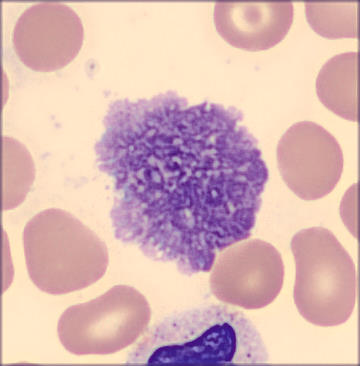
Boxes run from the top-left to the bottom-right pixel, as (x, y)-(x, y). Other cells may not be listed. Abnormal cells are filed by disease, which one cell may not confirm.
Microscope photo of a blood film.
Lysed cell: (93, 88)-(270, 276)